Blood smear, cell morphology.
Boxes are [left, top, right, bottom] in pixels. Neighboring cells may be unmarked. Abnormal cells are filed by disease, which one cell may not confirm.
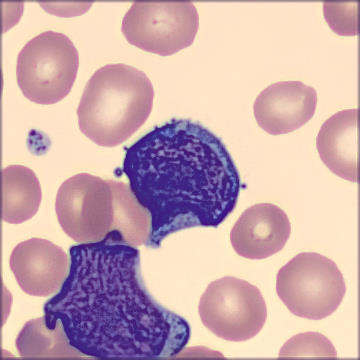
Lymphoblast: [36, 228, 190, 359]
Lymphoblast: [123, 115, 242, 244]